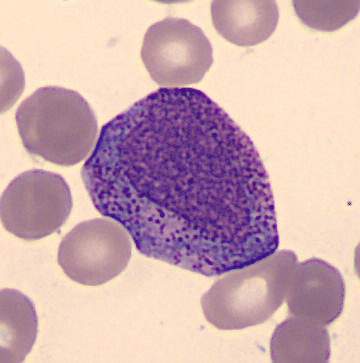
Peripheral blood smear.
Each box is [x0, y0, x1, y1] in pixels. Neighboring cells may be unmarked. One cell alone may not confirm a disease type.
Promyelocyte: [81, 83, 274, 278]